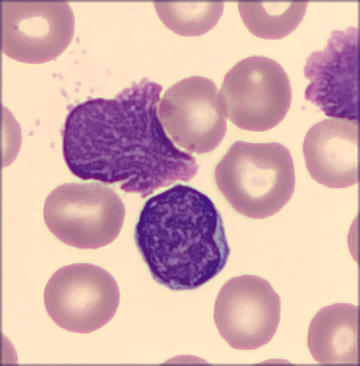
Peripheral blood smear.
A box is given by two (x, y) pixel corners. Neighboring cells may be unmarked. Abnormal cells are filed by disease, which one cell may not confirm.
Lysed cell: (54, 85)-(194, 184)
Chronic lymphocytic leukemia cell: (133, 182)-(230, 291)
Lysed cell: (307, 19)-(360, 121)
3 cells are marked: lysed cell (2) and chronic lymphocytic leukemia cell (1).